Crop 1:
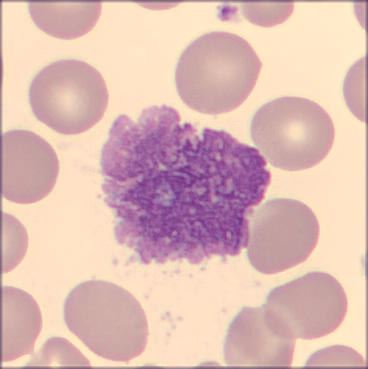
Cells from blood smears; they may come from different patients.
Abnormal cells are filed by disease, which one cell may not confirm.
Lysed cell.
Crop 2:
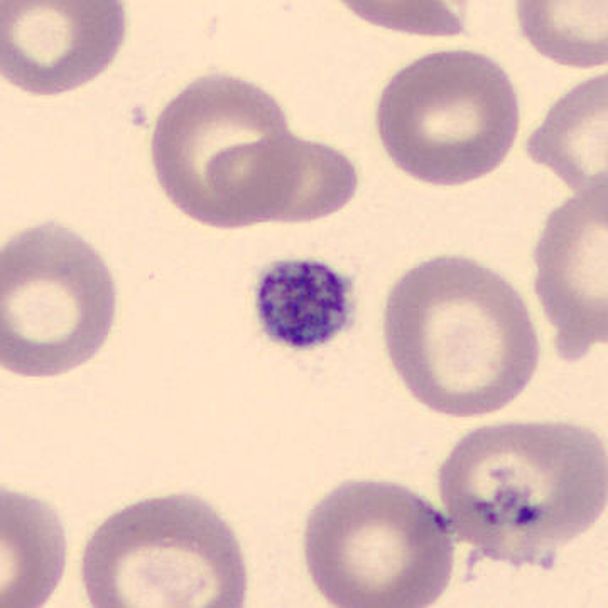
Giant platelet.
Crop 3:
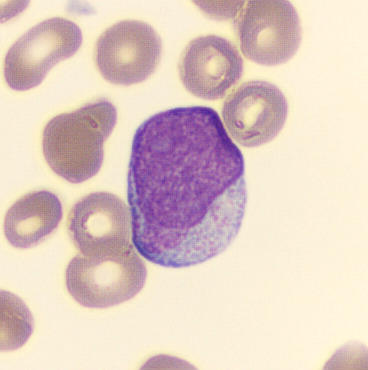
Acute promyelocytic leukemia (AML-M3) cell.